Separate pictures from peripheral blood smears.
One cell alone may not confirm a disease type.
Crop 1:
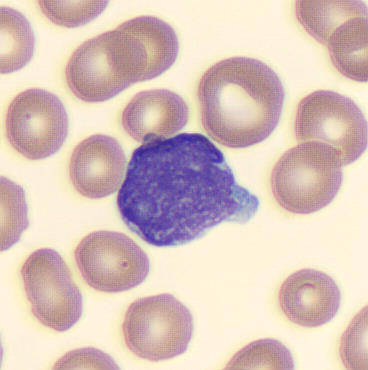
Lymphoblast.
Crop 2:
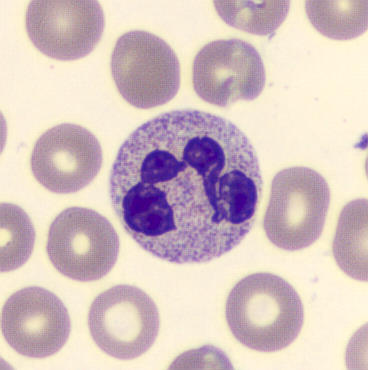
Neutrophil.
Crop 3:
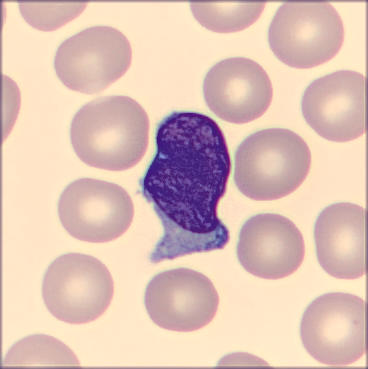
Sézary cell.
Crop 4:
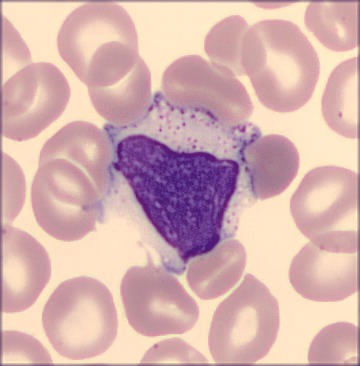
Large granular lymphocyte.